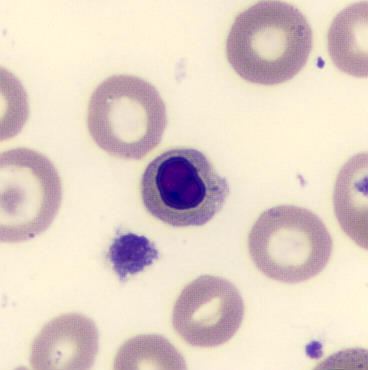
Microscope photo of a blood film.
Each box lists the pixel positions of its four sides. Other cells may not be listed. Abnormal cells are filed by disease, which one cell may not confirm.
Erythroblast: left=137, top=145, right=229, bottom=227